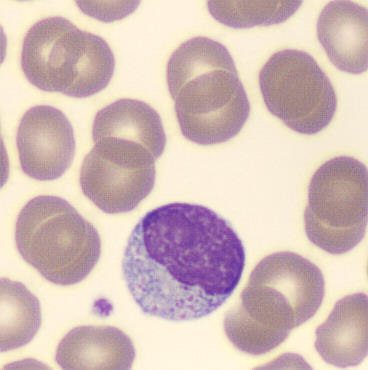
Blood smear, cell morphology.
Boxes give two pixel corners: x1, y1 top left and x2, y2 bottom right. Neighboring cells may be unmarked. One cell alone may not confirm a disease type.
x1=119 y1=198 x2=248 y2=324: large granular lymphocyte